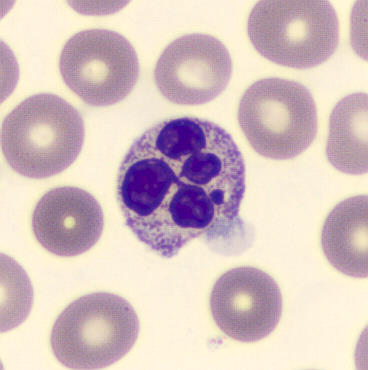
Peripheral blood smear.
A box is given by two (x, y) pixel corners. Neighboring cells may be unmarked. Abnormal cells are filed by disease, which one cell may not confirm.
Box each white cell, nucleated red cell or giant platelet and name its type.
Neutrophil: (113, 114)-(249, 260)